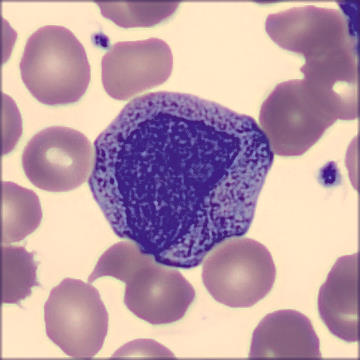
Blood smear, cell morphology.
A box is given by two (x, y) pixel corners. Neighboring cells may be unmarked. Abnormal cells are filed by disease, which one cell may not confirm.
(86, 86)-(272, 270): acute promyelocytic leukemia (AML-M3) cell